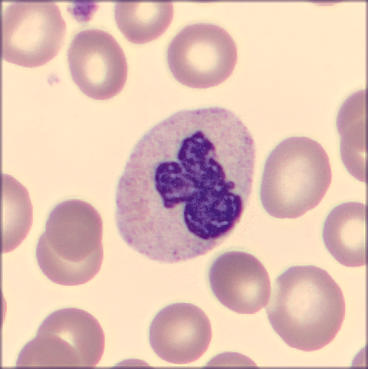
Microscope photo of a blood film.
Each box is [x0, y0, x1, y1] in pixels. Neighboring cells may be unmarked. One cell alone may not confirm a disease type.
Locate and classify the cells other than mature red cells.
Neutrophil: [114, 107, 256, 264]